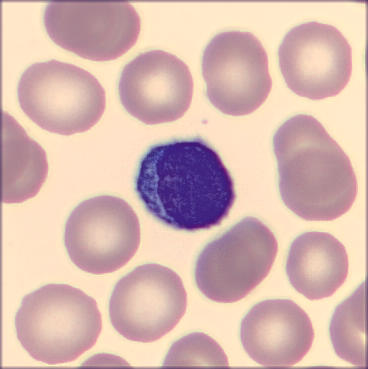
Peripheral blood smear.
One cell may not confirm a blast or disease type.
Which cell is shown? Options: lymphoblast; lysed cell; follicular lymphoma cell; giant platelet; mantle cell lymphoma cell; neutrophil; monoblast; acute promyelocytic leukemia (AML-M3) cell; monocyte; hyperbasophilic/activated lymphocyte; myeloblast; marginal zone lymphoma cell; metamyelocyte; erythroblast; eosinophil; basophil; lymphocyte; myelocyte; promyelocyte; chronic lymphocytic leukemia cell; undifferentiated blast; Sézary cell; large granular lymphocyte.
This is a lymphocyte.